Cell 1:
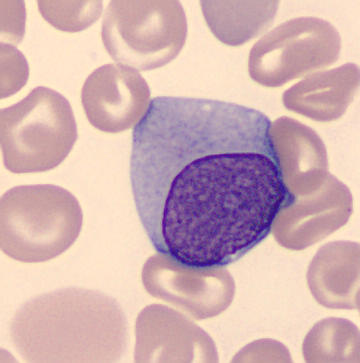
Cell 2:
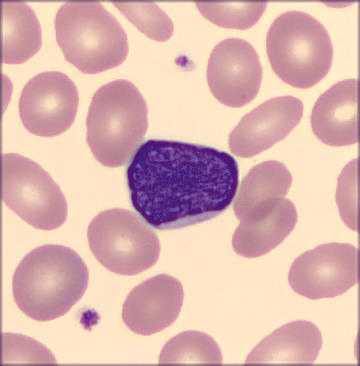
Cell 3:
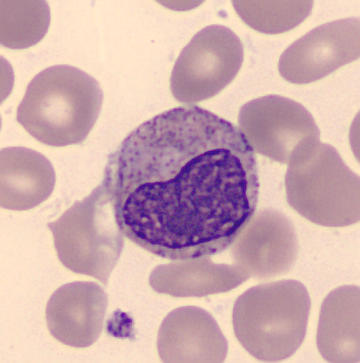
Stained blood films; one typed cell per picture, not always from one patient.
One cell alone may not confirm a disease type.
Cell 1: hyperbasophilic/activated lymphocyte
Cell 2: lymphoblast
Cell 3: metamyelocyte